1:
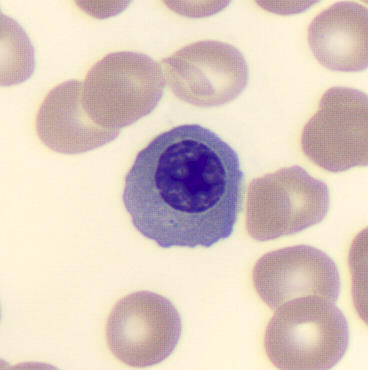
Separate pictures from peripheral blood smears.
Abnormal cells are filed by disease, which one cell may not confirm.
Erythroblast.
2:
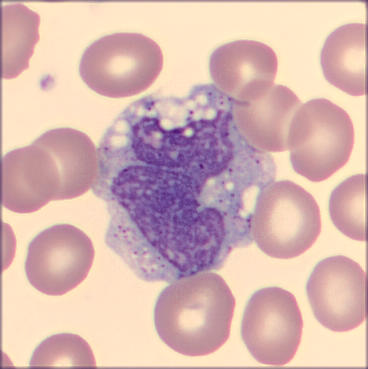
Monocyte.